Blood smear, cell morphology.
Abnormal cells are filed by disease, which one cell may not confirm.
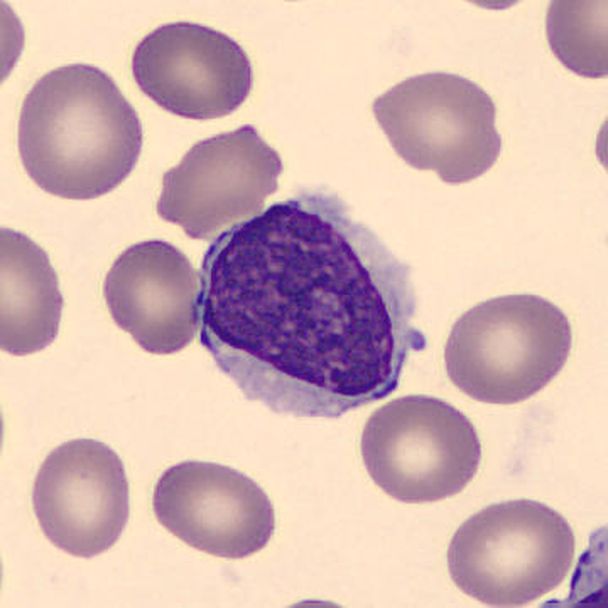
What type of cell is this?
This is a marginal zone lymphoma cell.